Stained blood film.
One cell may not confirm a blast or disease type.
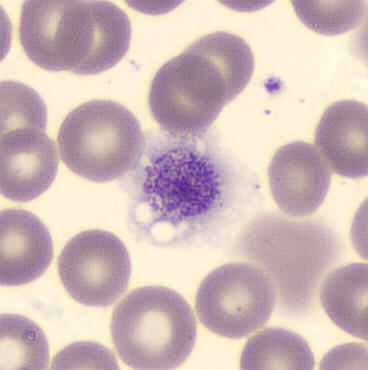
Giant platelet.